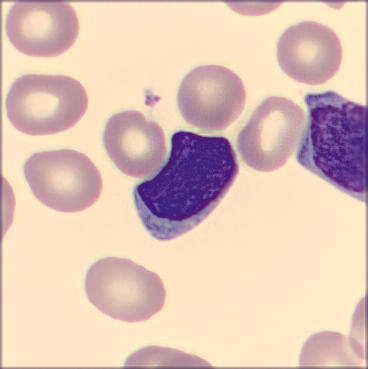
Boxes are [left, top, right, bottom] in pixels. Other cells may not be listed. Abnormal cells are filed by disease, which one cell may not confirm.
Microscope photo of a blood film.
Chronic lymphocytic leukemia cell: [132, 128, 239, 241]